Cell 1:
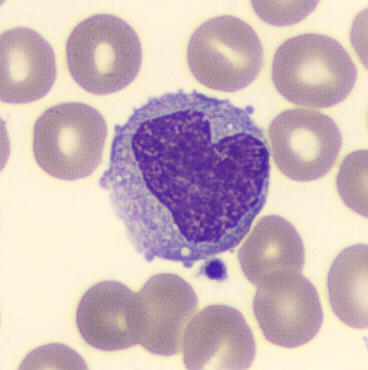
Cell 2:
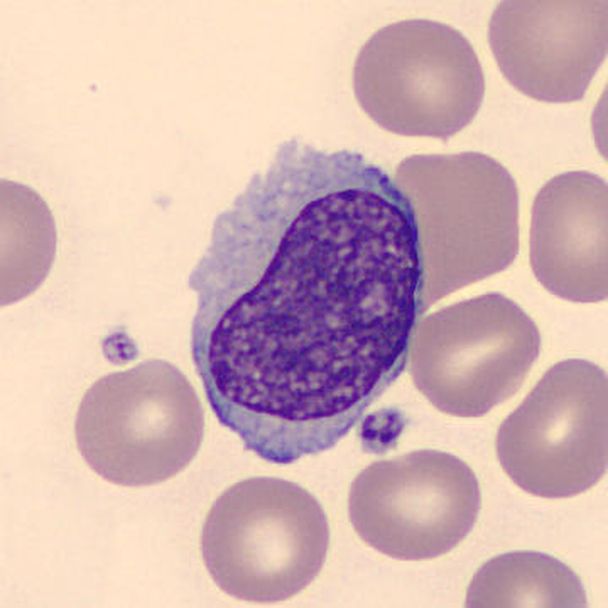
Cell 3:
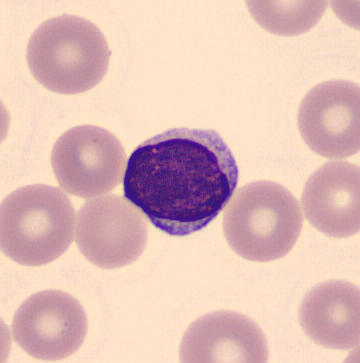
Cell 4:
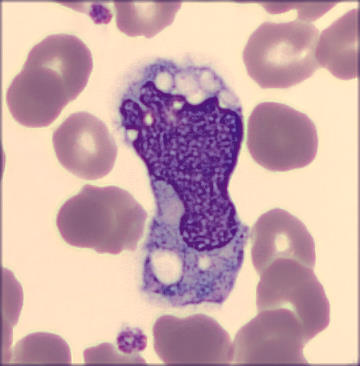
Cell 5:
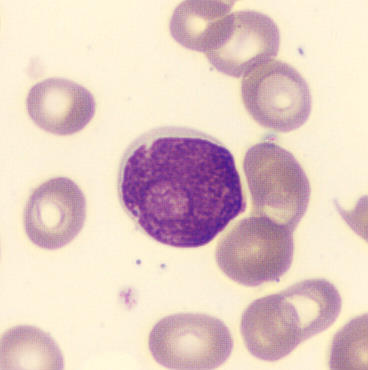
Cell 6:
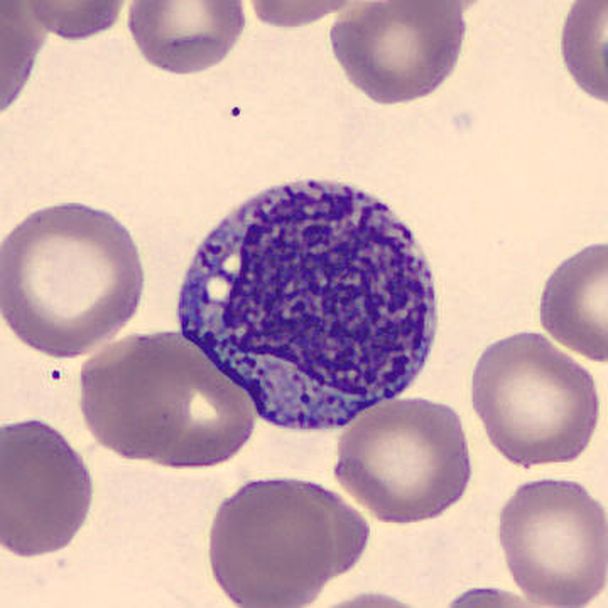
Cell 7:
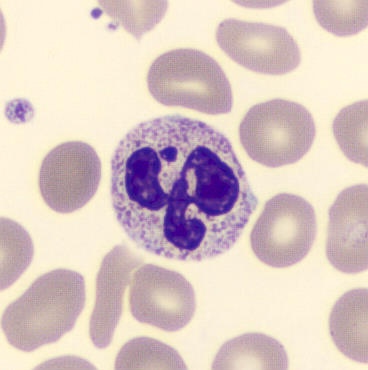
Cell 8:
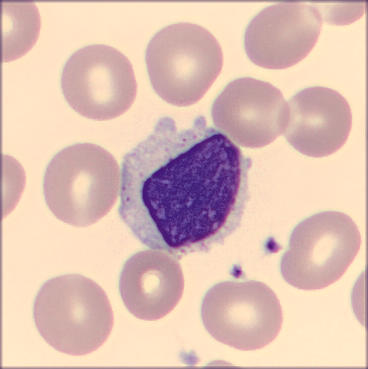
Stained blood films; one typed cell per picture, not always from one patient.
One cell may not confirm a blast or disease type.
Cell 1: monocyte
Cell 2: marginal zone lymphoma cell
Cell 3: chronic lymphocytic leukemia cell
Cell 4: monocyte
Cell 5: lymphoblast
Cell 6: myelocyte
Cell 7: neutrophil
Cell 8: large granular lymphocyte